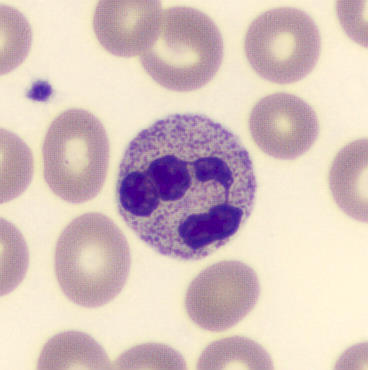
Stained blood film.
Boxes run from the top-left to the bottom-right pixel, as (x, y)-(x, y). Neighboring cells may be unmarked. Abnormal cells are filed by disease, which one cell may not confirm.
Neutrophil: (114, 110)-(260, 263)